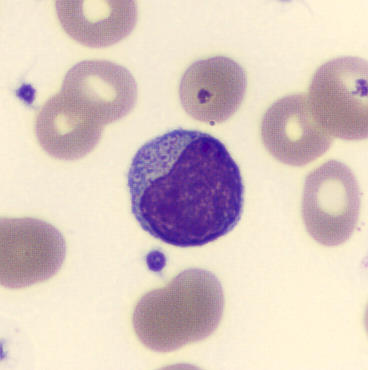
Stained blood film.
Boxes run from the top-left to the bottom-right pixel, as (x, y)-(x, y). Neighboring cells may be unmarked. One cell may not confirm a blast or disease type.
Large granular lymphocyte: (125, 125)-(247, 250)